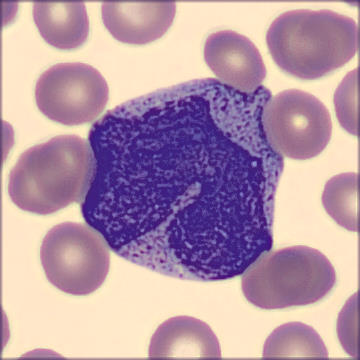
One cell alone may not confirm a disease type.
Microscope photo of a blood film.
Cell type: acute promyelocytic leukemia (AML-M3) cell.